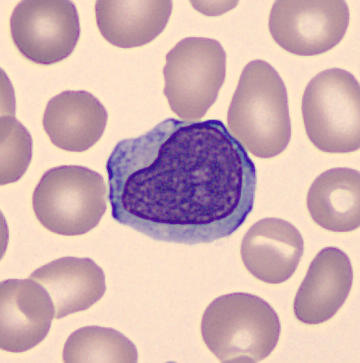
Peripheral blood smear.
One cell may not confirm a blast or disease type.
Classified as a hyperbasophilic/activated lymphocyte.